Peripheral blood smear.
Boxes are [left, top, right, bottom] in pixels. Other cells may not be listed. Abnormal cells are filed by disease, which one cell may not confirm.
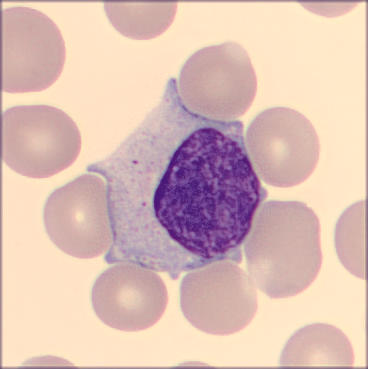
[94, 83, 265, 278]: large granular lymphocyte